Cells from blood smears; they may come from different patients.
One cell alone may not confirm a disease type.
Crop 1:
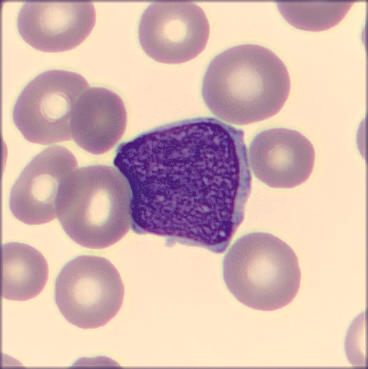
Undifferentiated blast.
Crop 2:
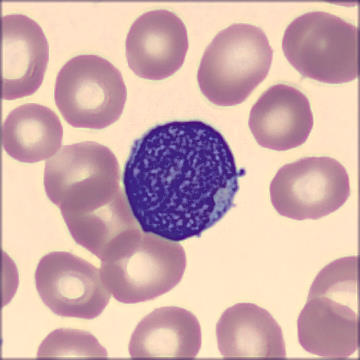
Undifferentiated blast.
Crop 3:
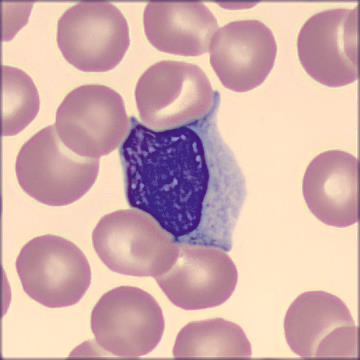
Large granular lymphocyte.
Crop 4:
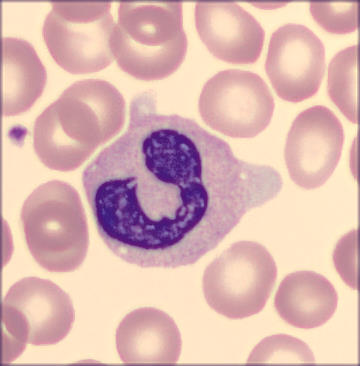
Neutrophil.
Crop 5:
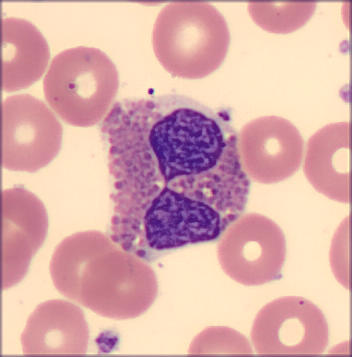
Eosinophil.
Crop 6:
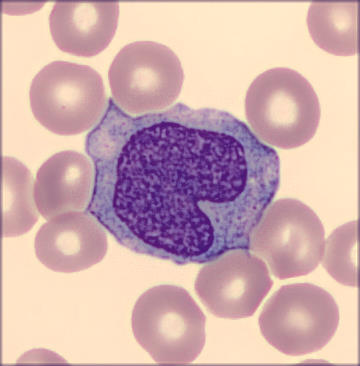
Monocyte.
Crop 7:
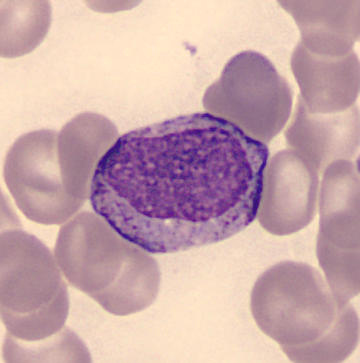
Myelocyte.
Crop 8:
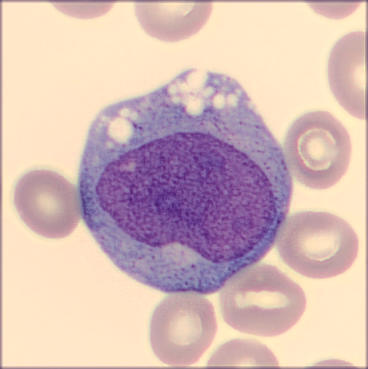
Monoblast.